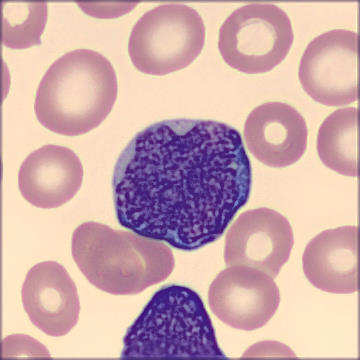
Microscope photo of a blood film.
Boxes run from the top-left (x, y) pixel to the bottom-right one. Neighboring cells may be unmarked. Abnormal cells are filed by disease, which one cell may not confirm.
(111, 115) to (254, 252): undifferentiated blast